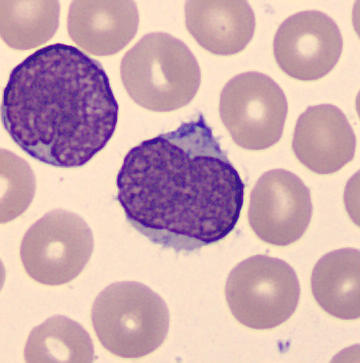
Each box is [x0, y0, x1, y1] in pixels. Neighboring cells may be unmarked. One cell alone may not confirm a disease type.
Blood smear, cell morphology.
[0, 42, 120, 168]: mantle cell lymphoma cell
[113, 116, 245, 254]: mantle cell lymphoma cell